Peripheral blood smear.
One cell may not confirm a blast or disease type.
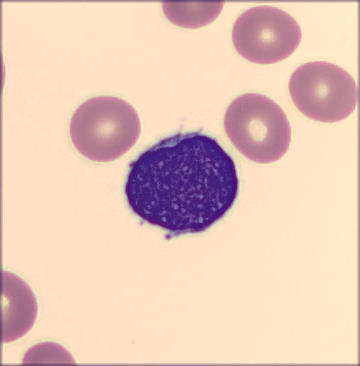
Lymphoblast.